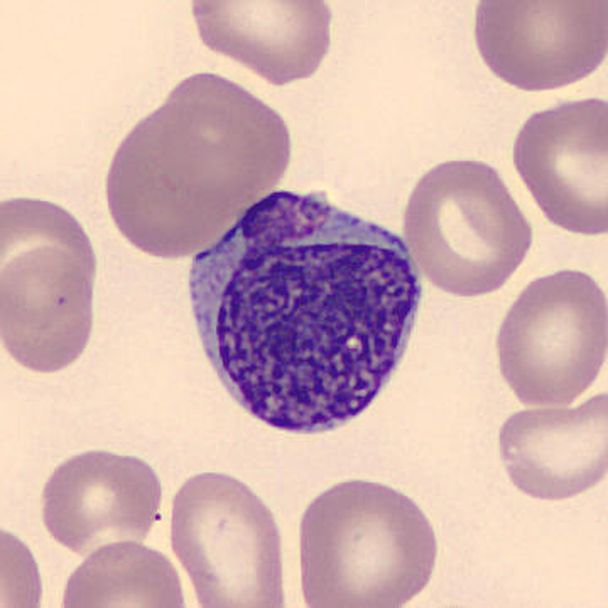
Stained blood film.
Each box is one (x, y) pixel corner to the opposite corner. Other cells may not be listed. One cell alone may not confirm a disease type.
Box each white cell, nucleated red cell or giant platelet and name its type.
Myeloblast: (186, 188) to (425, 438)